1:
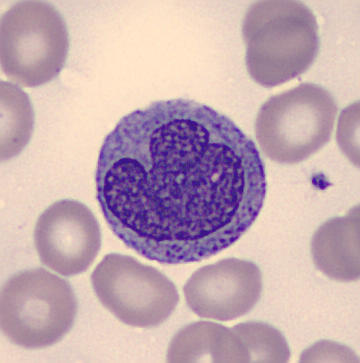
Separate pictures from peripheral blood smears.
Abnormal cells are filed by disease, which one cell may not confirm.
Monoblast.
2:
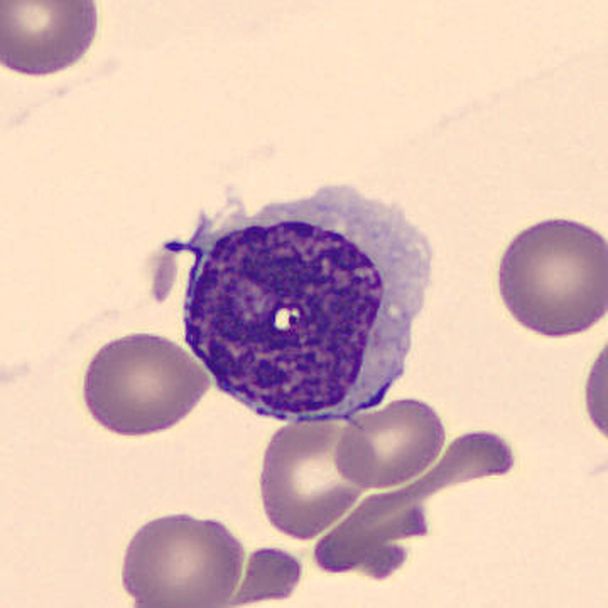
Marginal zone lymphoma cell.